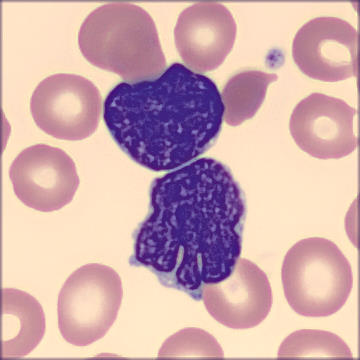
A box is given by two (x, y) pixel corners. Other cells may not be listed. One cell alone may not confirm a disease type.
Blood smear, cell morphology.
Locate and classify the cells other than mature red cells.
Undifferentiated blast: (103, 60)-(225, 173)
Undifferentiated blast: (131, 154)-(247, 299)